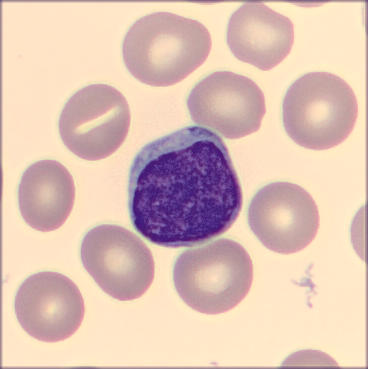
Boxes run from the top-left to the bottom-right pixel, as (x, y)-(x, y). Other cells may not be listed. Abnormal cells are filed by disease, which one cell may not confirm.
Microscope photo of a blood film.
(126, 124)-(243, 249): chronic lymphocytic leukemia cell